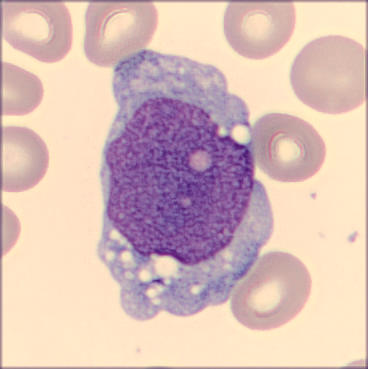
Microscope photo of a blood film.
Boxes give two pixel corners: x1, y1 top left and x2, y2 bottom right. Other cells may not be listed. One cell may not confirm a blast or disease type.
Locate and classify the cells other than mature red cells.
Monoblast: x1=94 y1=44 x2=268 y2=320